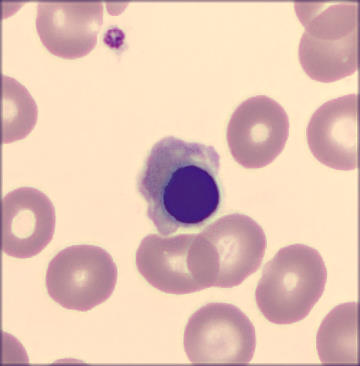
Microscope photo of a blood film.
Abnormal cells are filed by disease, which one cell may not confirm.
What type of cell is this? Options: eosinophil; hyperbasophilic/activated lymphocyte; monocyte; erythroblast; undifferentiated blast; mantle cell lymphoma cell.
Erythroblast.